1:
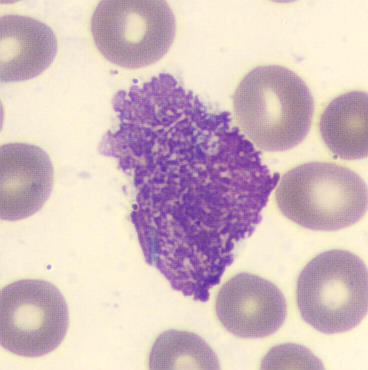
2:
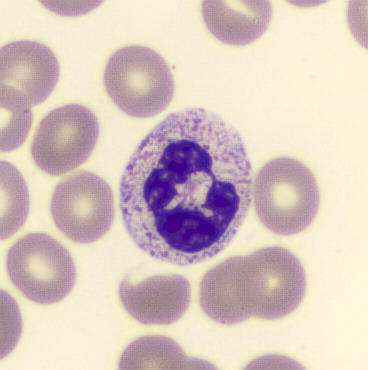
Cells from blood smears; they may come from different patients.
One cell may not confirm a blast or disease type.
1: lysed cell
2: neutrophil